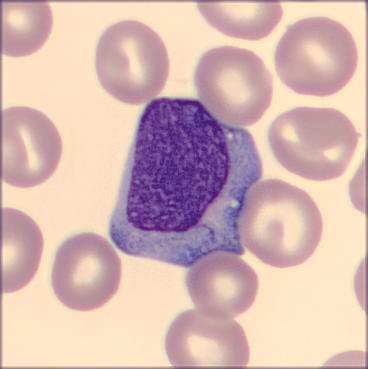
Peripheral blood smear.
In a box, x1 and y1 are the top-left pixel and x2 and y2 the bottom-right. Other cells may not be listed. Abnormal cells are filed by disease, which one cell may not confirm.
x1=105 y1=95 x2=261 y2=268: hyperbasophilic/activated lymphocyte